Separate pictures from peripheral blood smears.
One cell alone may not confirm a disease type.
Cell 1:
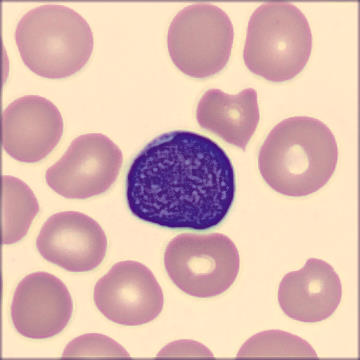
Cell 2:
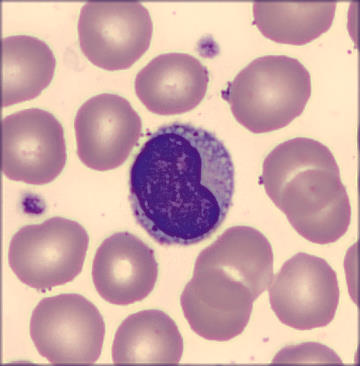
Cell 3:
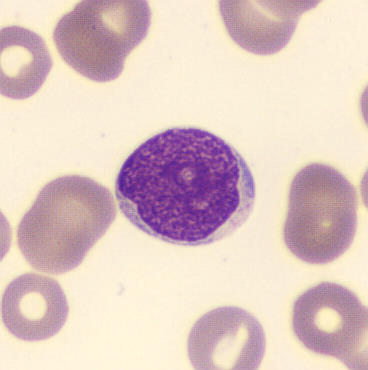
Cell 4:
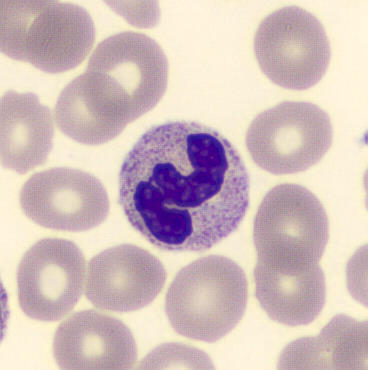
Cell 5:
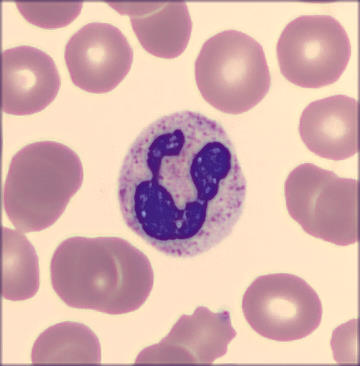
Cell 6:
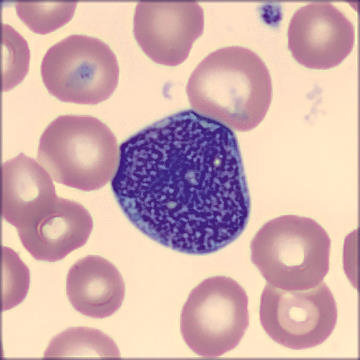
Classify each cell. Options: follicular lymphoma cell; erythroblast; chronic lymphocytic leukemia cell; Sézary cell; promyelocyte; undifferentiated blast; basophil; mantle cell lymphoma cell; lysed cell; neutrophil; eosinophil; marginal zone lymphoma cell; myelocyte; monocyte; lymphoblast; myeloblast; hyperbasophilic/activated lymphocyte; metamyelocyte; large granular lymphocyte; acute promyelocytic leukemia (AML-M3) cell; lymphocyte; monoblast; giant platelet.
Cell 1: undifferentiated blast
Cell 2: large granular lymphocyte
Cell 3: undifferentiated blast
Cell 4: neutrophil
Cell 5: neutrophil
Cell 6: undifferentiated blast